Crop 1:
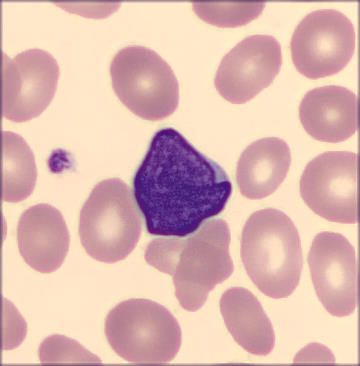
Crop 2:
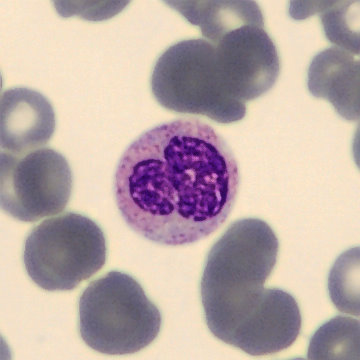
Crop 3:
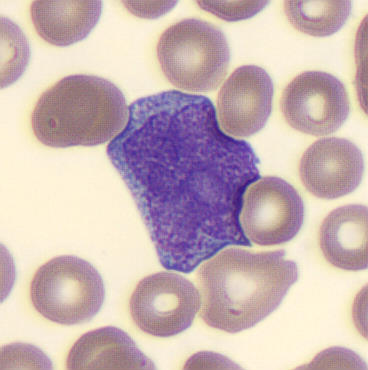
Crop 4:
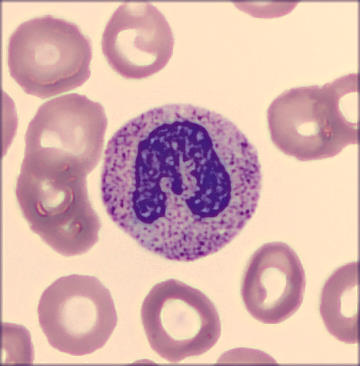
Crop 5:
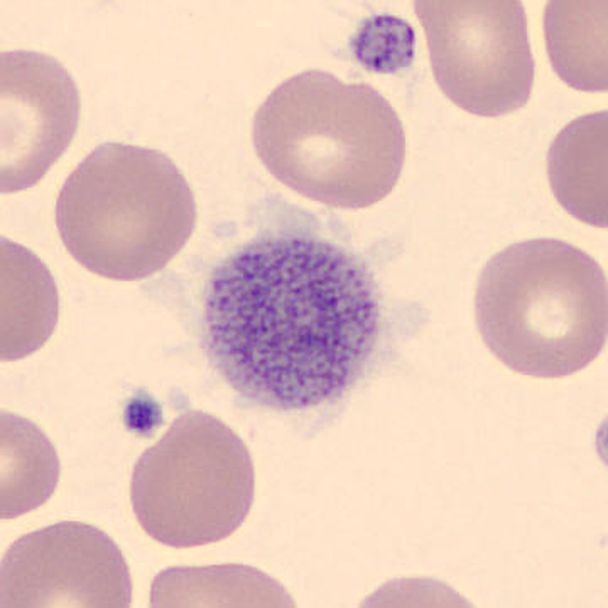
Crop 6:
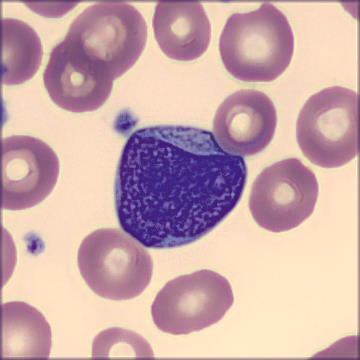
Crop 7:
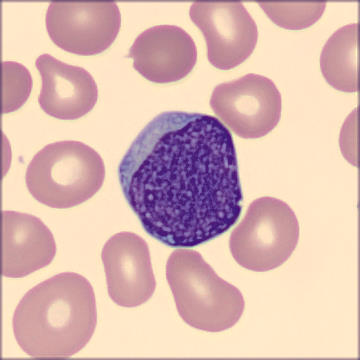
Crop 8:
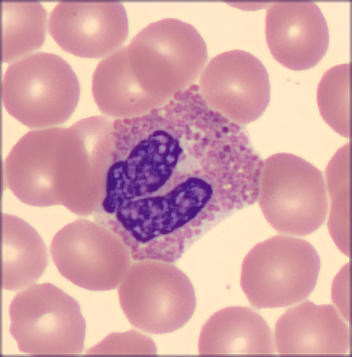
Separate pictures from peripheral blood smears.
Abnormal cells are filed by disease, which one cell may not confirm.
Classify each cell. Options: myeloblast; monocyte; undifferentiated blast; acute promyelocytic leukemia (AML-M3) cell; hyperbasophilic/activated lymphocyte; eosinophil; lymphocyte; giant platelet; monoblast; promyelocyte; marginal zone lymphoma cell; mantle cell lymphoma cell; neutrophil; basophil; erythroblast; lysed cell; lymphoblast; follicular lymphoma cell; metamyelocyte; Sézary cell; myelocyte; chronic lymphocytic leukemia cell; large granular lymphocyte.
Crop 1: lymphoblast
Crop 2: neutrophil
Crop 3: myeloblast
Crop 4: neutrophil
Crop 5: giant platelet
Crop 6: myeloblast
Crop 7: undifferentiated blast
Crop 8: eosinophil